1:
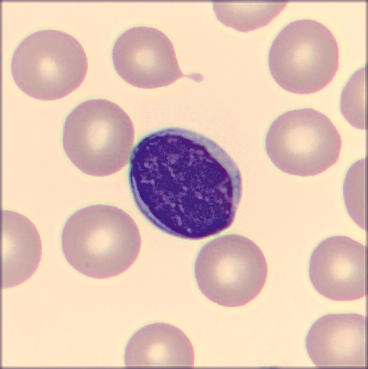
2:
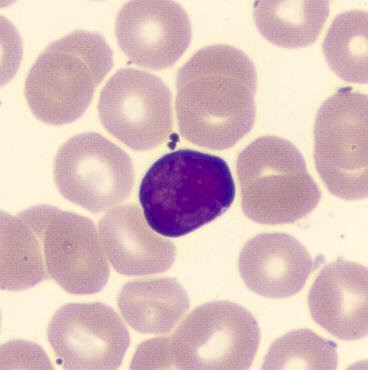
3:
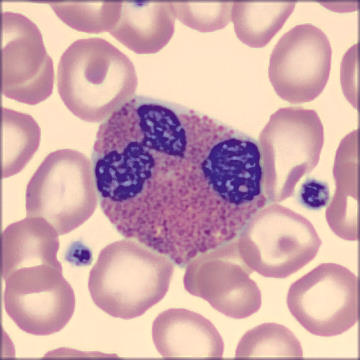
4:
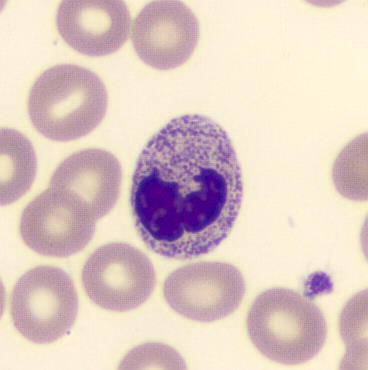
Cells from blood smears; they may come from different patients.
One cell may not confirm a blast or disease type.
1: chronic lymphocytic leukemia cell
2: follicular lymphoma cell
3: eosinophil
4: neutrophil